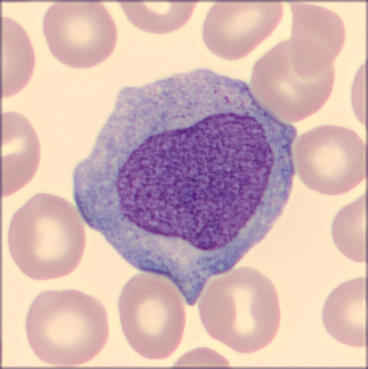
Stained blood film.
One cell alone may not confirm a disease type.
Classified as a monoblast.